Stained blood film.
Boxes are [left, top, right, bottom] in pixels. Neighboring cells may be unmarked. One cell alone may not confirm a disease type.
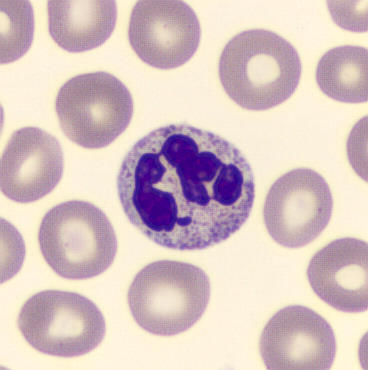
Neutrophil: [115, 119, 258, 254]